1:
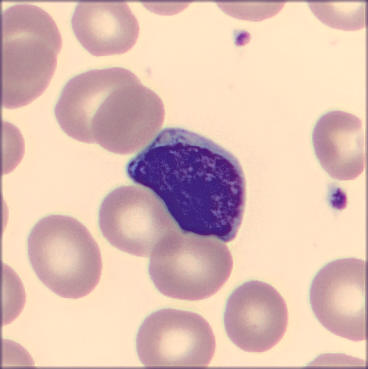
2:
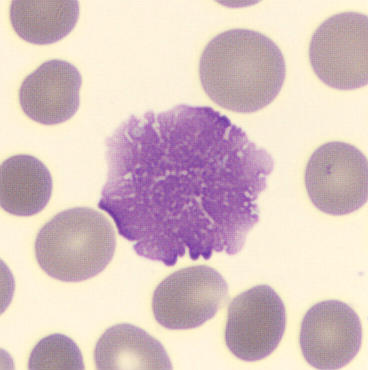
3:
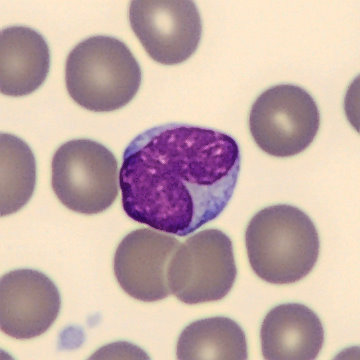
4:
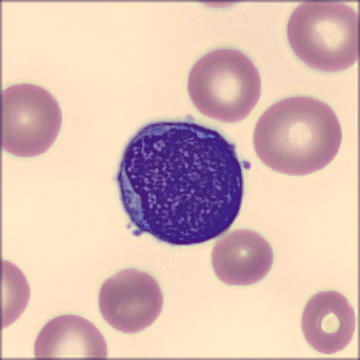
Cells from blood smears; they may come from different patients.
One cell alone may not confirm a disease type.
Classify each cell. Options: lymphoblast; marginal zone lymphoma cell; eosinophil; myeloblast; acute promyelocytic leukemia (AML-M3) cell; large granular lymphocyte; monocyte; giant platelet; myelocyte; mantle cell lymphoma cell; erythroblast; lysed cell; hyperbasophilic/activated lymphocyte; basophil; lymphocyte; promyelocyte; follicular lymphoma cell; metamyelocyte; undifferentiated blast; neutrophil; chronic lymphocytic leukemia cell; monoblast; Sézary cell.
1: chronic lymphocytic leukemia cell
2: lysed cell
3: follicular lymphoma cell
4: undifferentiated blast